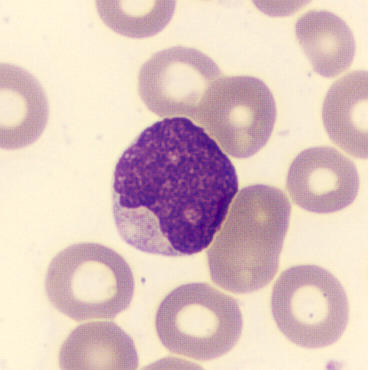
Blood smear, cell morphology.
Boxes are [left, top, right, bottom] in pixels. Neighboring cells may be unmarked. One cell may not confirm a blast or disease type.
Myeloblast: [108, 115, 240, 260]